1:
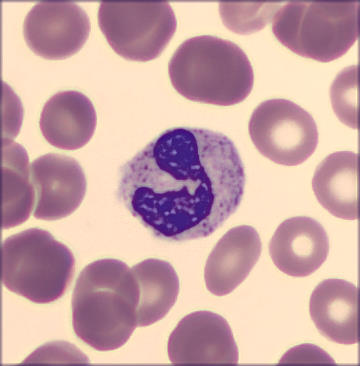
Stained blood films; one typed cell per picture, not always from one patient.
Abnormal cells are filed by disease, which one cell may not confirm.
Neutrophil.
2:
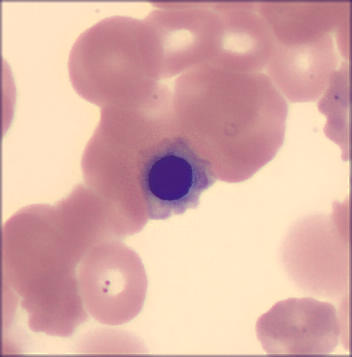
Erythroblast.